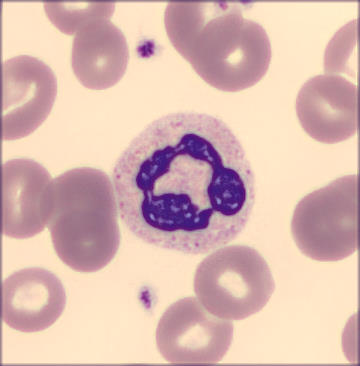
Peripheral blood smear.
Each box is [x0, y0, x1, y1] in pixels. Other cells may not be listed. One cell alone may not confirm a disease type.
Neutrophil: [112, 109, 256, 258]